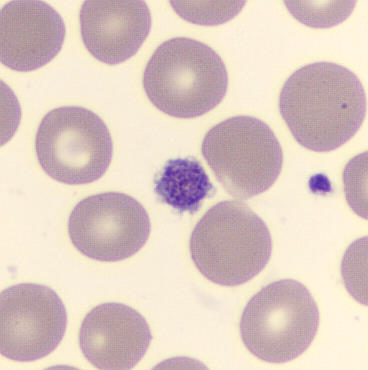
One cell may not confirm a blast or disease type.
Blood smear, cell morphology.
This is a giant platelet.